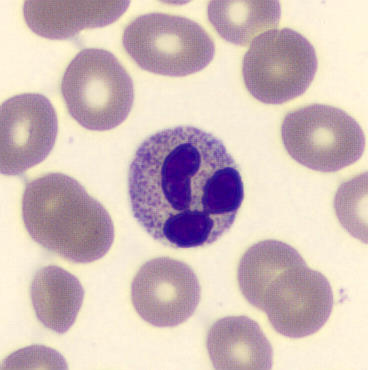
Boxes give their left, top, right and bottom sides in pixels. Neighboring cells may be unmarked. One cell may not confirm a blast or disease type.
Microscope photo of a blood film.
Neutrophil: left=126, top=122, right=246, bottom=250